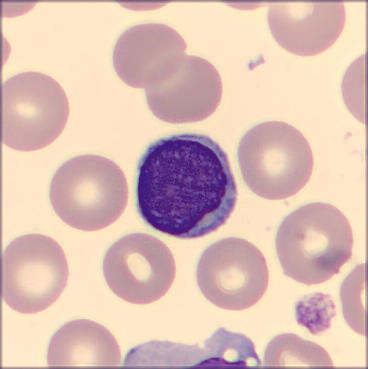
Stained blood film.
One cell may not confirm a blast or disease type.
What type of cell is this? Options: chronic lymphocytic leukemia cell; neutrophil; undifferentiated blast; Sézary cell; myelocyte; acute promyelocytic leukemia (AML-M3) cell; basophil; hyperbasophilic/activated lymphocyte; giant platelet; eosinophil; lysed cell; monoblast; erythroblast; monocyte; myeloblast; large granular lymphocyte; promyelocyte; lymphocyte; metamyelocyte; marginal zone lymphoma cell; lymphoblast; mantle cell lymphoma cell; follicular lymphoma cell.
This is a chronic lymphocytic leukemia cell.